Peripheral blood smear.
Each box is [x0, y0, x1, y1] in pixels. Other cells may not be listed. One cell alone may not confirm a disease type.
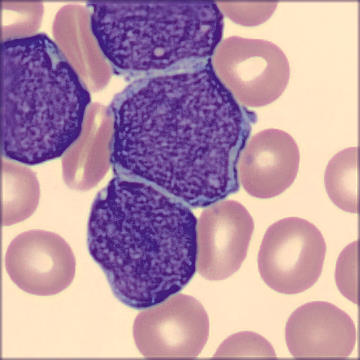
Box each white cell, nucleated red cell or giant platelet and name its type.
Undifferentiated blast: [1, 31, 90, 166]
Undifferentiated blast: [80, 76, 251, 199]
Undifferentiated blast: [80, 187, 194, 303]
Undifferentiated blast: [86, 0, 223, 78]
4 cells are marked: undifferentiated blast (4).